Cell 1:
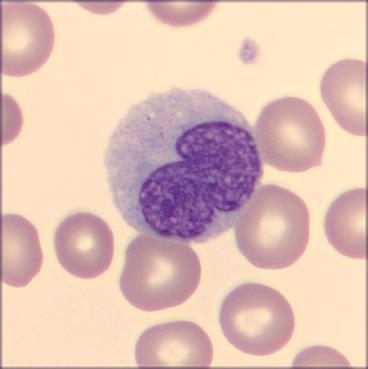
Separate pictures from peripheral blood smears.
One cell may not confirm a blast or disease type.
Monocyte.
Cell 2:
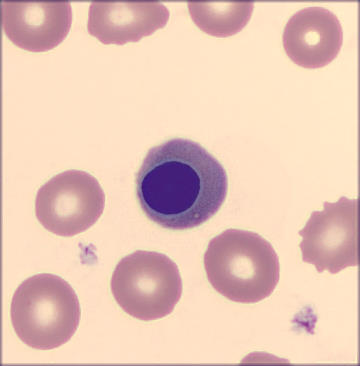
Erythroblast.
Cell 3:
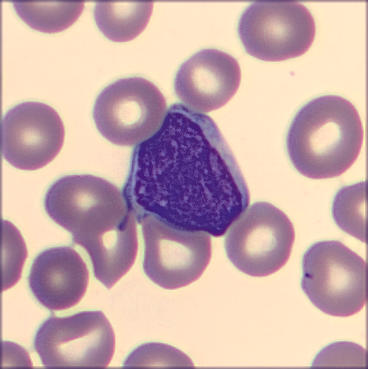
Lymphoblast.
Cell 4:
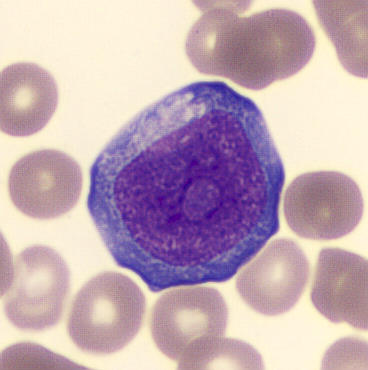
Monoblast.